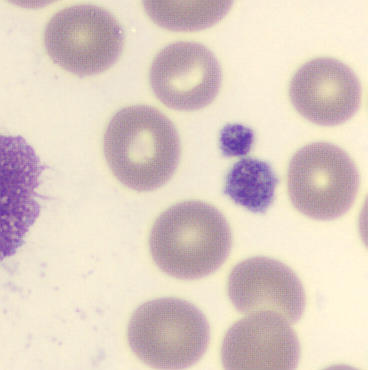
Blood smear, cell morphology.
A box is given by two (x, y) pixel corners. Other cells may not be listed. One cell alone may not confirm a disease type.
Giant platelet: (216, 157)-(274, 217)